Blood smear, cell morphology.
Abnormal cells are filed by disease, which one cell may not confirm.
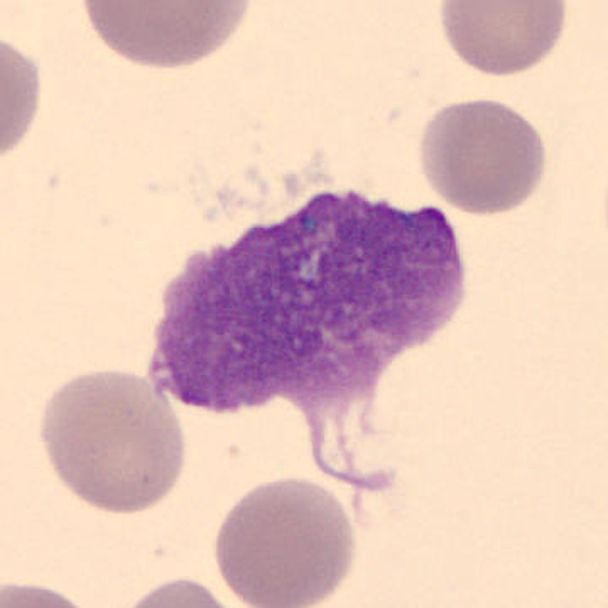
Lysed cell.